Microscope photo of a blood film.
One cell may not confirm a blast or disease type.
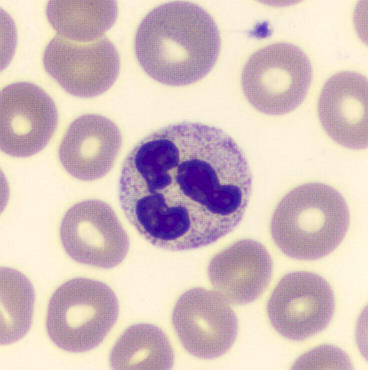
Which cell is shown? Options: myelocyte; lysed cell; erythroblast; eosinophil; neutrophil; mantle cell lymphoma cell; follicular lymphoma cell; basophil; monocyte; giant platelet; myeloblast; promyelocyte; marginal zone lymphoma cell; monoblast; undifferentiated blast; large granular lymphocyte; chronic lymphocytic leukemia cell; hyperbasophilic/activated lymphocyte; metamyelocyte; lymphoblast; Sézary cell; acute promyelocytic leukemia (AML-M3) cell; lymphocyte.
Neutrophil.